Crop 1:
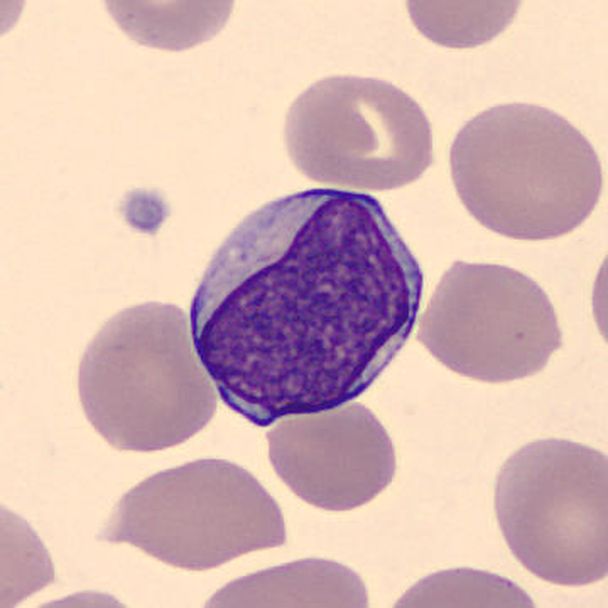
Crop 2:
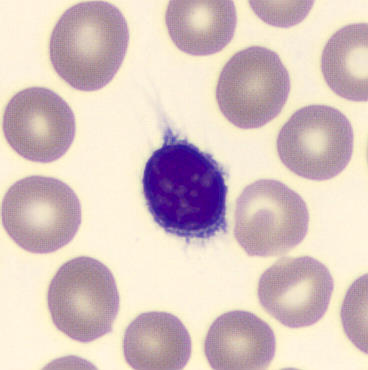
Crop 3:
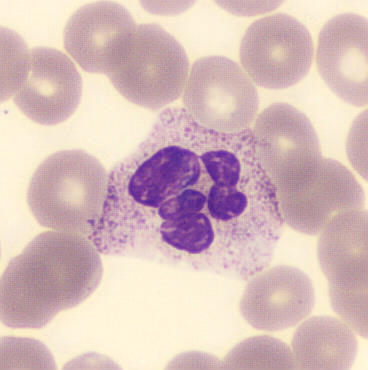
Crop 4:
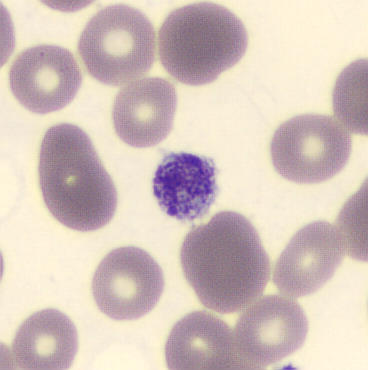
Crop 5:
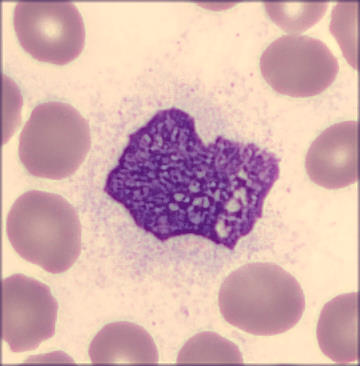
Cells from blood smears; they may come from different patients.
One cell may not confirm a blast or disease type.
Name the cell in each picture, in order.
Crop 1: marginal zone lymphoma cell
Crop 2: lymphocyte
Crop 3: neutrophil
Crop 4: giant platelet
Crop 5: lysed cell